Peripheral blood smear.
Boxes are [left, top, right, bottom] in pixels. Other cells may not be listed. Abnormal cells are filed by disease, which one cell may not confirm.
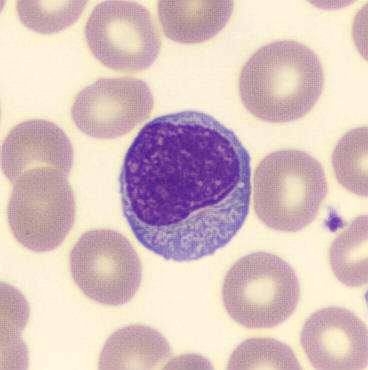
Hyperbasophilic/activated lymphocyte: [115, 108, 256, 264]